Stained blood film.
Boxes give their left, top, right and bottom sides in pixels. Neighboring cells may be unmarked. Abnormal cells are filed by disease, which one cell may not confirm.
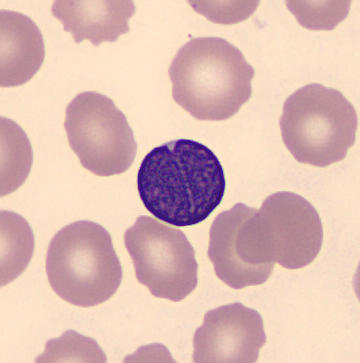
left=134, top=136, right=226, bottom=226: follicular lymphoma cell